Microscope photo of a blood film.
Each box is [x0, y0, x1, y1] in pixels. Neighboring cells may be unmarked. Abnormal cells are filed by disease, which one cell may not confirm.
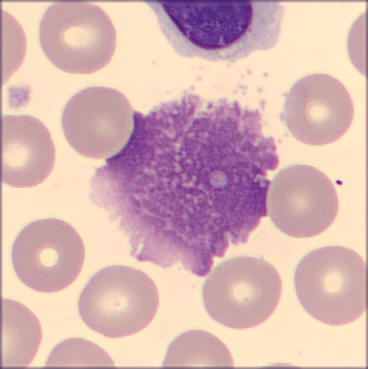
Lysed cell: [91, 92, 278, 277]